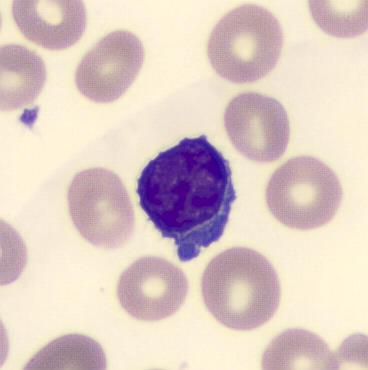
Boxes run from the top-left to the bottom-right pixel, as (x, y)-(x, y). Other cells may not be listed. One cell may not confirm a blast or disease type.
Stained blood film.
Lymphocyte: (135, 133)-(238, 260)